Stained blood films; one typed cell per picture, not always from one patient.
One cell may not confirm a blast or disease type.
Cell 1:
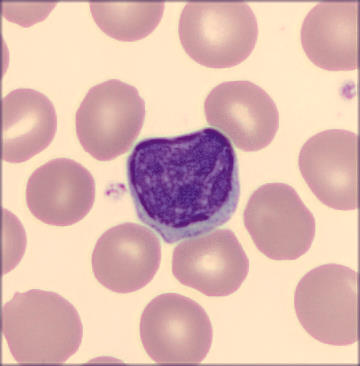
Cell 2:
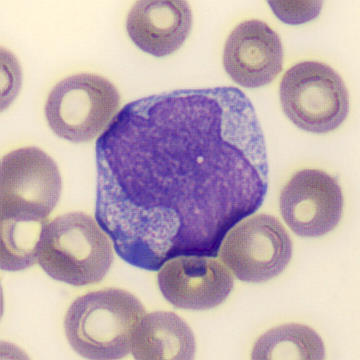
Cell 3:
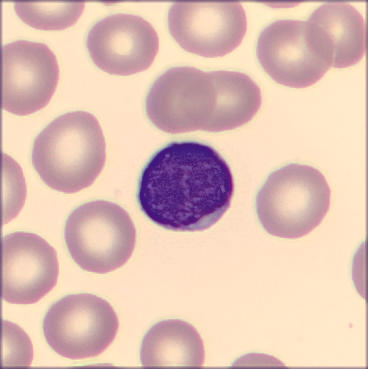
Cell 1: chronic lymphocytic leukemia cell
Cell 2: acute promyelocytic leukemia (AML-M3) cell
Cell 3: chronic lymphocytic leukemia cell